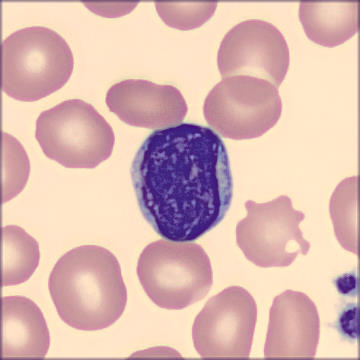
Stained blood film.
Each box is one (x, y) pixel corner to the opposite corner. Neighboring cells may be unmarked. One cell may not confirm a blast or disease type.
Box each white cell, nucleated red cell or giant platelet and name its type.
Chronic lymphocytic leukemia cell: (130, 120) to (235, 242)
Chronic lymphocytic leukemia cell: (335, 301) to (358, 347)